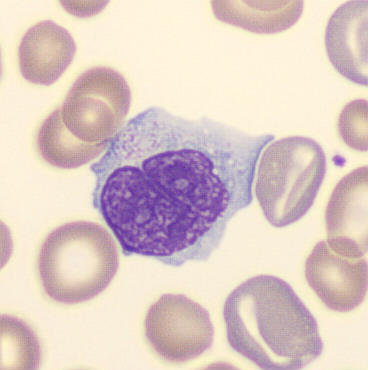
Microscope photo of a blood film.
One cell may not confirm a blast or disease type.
The cell is a hyperbasophilic/activated lymphocyte.